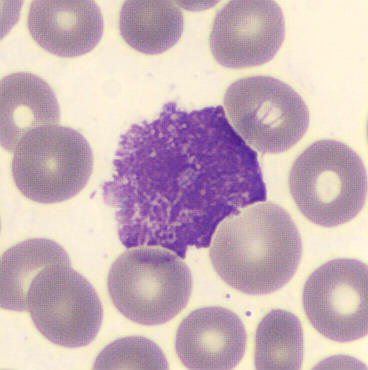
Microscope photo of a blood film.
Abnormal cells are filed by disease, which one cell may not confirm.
Lysed cell.